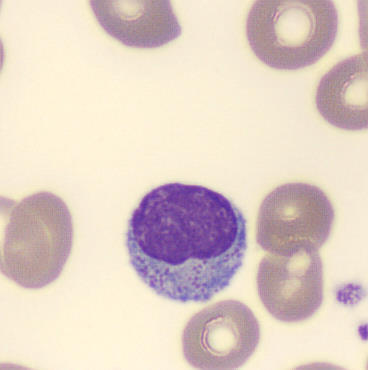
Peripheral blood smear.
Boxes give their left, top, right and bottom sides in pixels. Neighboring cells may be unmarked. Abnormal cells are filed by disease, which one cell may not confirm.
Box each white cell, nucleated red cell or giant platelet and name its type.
Large granular lymphocyte: left=123, top=178, right=250, bottom=306